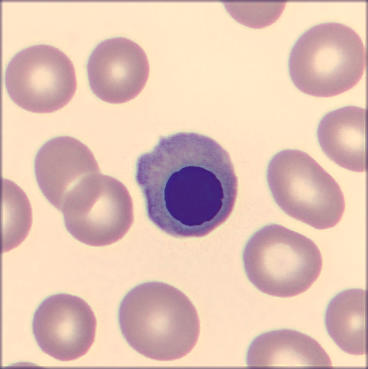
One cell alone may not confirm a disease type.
Microscope photo of a blood film.
Classified as an erythroblast.